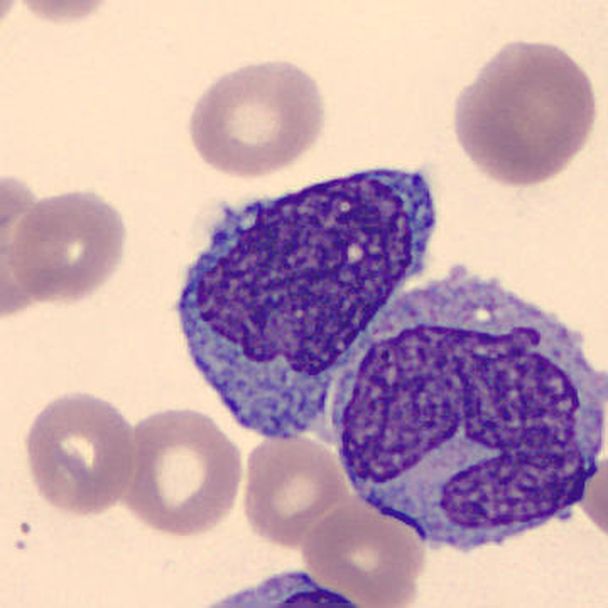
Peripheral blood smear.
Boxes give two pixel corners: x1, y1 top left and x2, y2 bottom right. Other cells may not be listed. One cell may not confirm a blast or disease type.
x1=328 y1=267 x2=608 y2=552: monocyte